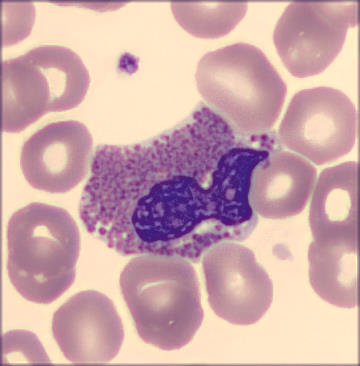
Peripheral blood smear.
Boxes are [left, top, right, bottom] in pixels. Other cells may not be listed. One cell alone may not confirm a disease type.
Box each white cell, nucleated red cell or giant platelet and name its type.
Eosinophil: [76, 106, 270, 264]